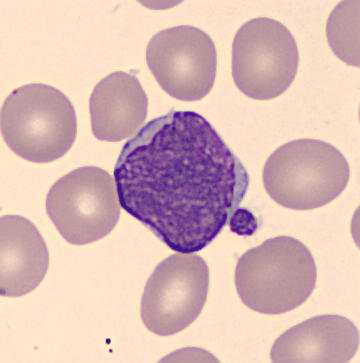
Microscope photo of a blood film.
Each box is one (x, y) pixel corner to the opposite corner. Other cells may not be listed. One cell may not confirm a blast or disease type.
(112, 106) to (243, 254): mantle cell lymphoma cell